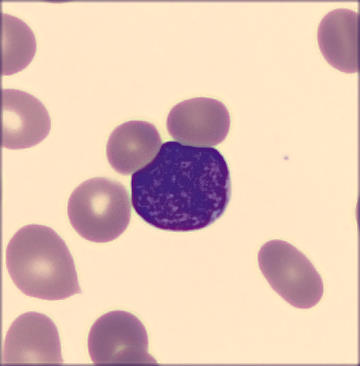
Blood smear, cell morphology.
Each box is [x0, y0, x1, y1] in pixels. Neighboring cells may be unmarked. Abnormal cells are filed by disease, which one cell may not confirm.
Follicular lymphoma cell: [129, 140, 232, 233]